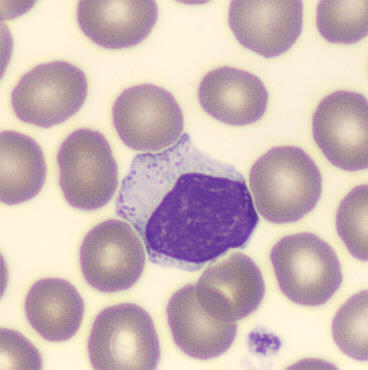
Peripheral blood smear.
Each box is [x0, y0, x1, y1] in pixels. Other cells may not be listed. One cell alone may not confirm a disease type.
Large granular lymphocyte: [116, 133, 260, 273]